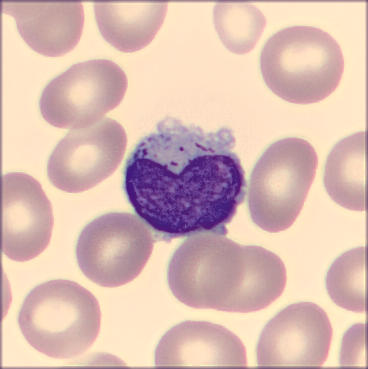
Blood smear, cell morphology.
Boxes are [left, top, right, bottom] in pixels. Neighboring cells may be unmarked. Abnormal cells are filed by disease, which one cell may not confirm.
[121, 118, 246, 242]: large granular lymphocyte